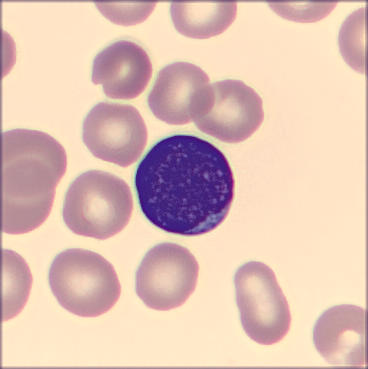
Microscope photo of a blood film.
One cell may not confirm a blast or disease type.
Cell type: lymphoblast.